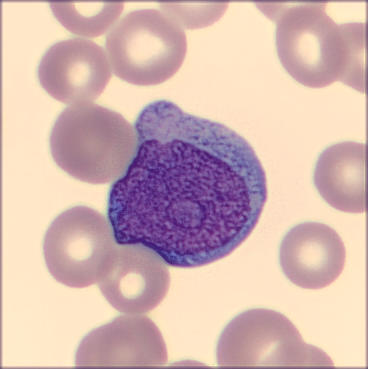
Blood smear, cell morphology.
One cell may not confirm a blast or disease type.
Classified as a myeloblast.